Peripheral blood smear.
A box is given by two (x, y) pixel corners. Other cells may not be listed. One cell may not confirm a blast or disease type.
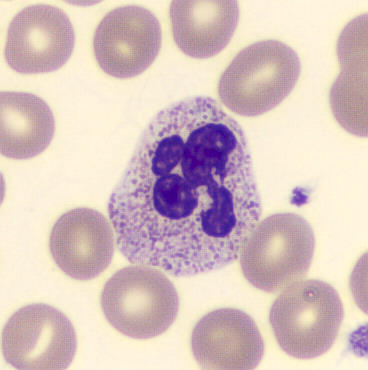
Neutrophil: (104, 95)-(263, 279)